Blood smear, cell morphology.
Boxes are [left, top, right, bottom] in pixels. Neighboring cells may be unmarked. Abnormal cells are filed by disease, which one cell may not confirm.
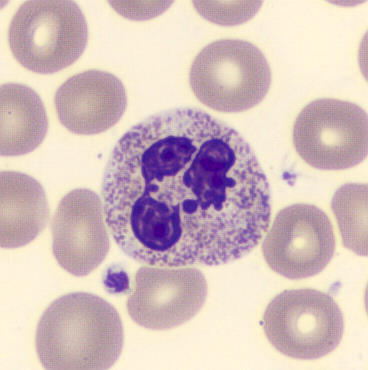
Neutrophil: [97, 104, 275, 271]